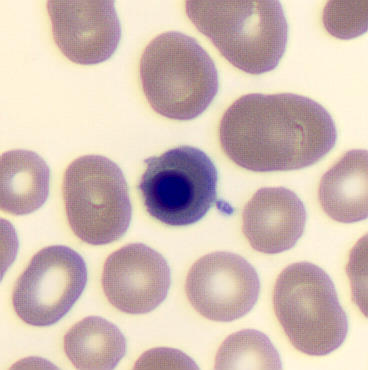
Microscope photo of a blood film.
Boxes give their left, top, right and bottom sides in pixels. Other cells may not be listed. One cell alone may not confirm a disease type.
Erythroblast: left=137, top=143, right=220, bottom=229